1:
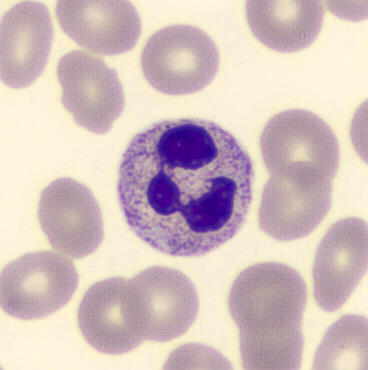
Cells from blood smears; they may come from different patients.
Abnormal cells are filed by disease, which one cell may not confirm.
Neutrophil.
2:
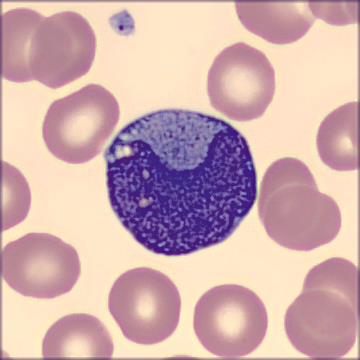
Myeloblast.
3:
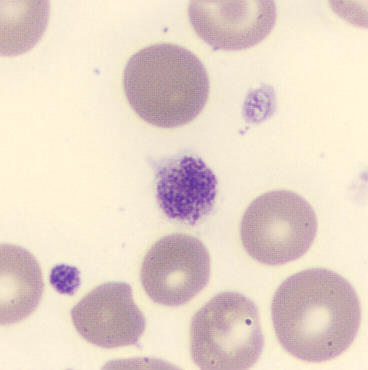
Giant platelet.
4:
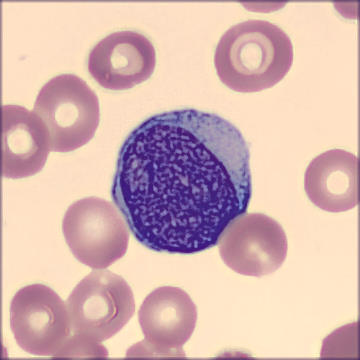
Undifferentiated blast.
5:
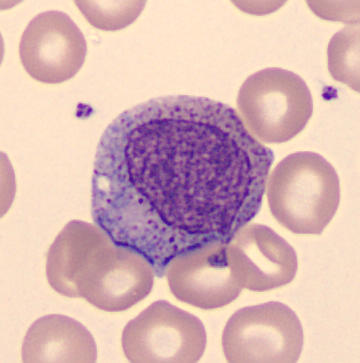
Myelocyte.
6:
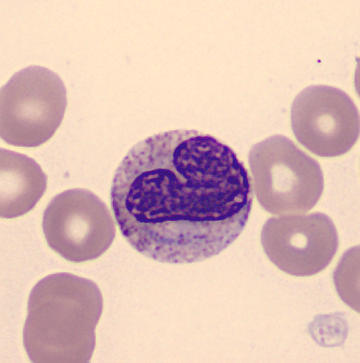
Metamyelocyte.